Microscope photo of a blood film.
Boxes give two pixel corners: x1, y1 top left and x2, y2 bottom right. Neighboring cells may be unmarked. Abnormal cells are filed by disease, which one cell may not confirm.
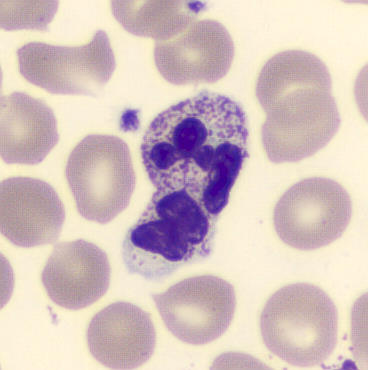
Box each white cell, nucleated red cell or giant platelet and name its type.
Neutrophil: x1=124 y1=87 x2=252 y2=285